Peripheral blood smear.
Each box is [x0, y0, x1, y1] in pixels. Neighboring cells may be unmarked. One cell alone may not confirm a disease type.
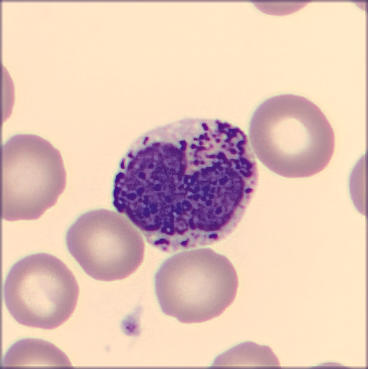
Basophil: [111, 115, 258, 251]